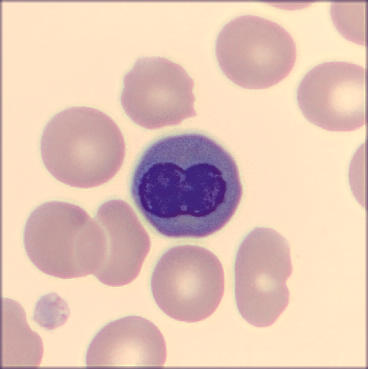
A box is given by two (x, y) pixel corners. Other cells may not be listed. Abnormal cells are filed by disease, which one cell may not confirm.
Peripheral blood smear.
(130, 131)-(242, 240): erythroblast